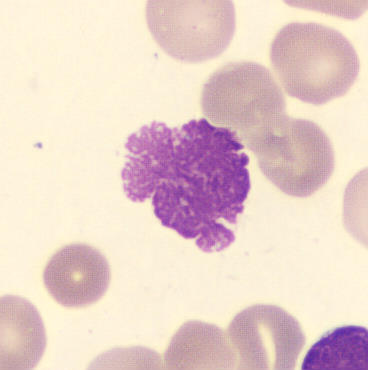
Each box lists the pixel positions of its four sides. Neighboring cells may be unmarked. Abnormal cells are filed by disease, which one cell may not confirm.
Stained blood film.
left=119, top=115, right=254, bottom=252: lysed cell